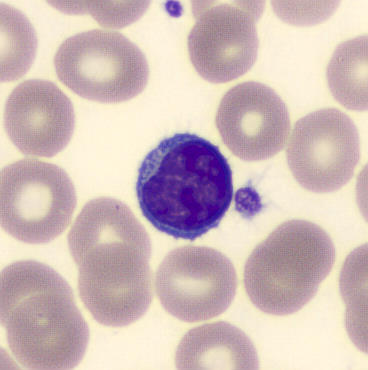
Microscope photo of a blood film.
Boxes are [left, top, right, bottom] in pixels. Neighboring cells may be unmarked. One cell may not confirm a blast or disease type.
Lymphocyte: [134, 129, 234, 240]